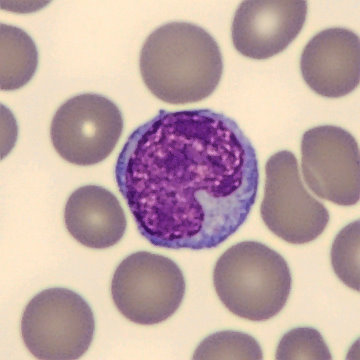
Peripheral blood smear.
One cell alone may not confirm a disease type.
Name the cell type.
This is a follicular lymphoma cell.